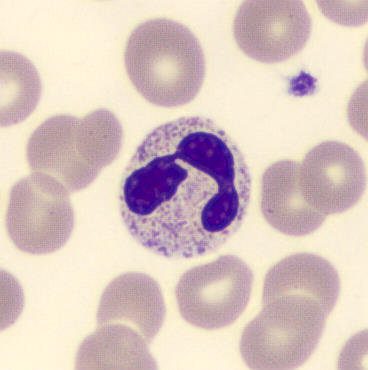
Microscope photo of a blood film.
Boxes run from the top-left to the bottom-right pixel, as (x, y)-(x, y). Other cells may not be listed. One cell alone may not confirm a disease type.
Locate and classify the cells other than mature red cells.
Neutrophil: (118, 115)-(255, 262)